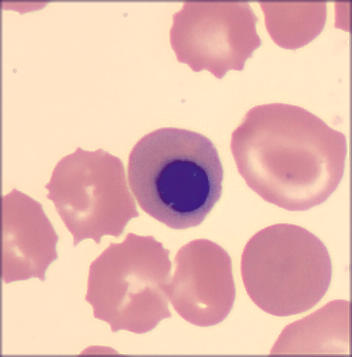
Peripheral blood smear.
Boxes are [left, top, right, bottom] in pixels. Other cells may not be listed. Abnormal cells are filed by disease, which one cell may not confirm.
Erythroblast: [127, 126, 224, 230]